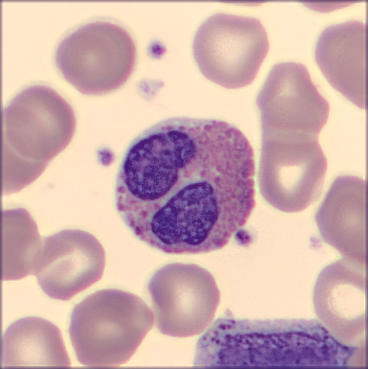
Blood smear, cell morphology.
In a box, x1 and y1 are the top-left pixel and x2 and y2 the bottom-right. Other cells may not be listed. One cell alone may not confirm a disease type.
x1=113 y1=115 x2=257 y2=258: eosinophil